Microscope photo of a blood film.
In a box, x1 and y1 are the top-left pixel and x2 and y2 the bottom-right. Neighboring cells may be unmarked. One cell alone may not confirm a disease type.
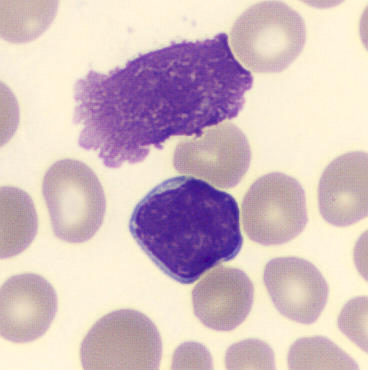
Lysed cell: x1=59 y1=24 x2=258 y2=149
Chronic lymphocytic leukemia cell: x1=127 y1=173 x2=244 y2=284